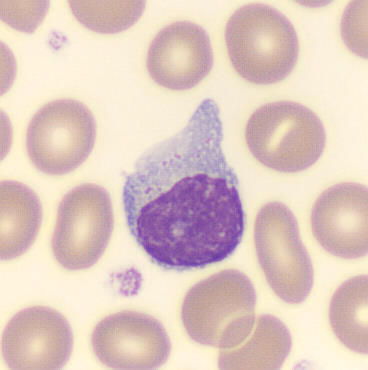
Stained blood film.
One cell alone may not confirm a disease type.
Large granular lymphocyte.